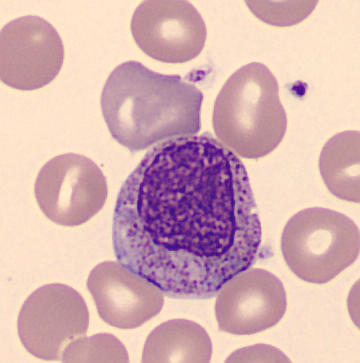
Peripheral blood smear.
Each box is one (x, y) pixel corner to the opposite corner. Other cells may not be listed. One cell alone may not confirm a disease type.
Myelocyte: (110, 132) to (261, 300)